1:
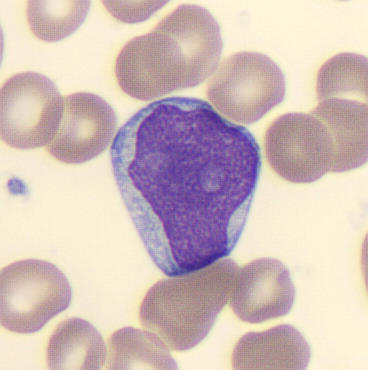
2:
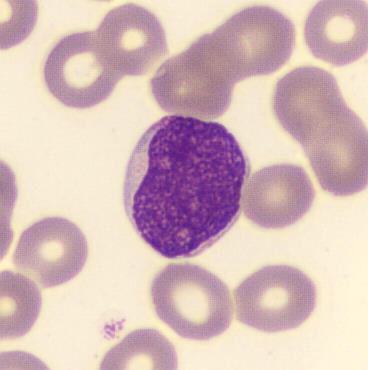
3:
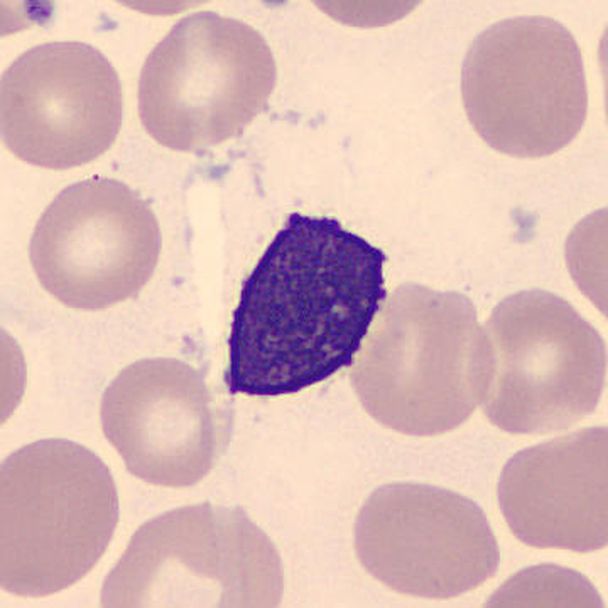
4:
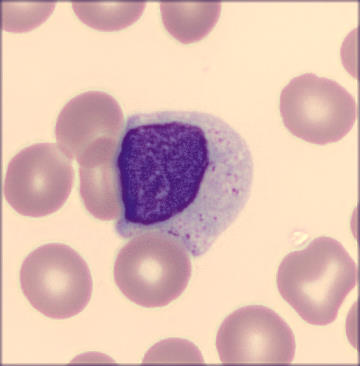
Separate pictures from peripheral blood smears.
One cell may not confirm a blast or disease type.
1: undifferentiated blast
2: myeloblast
3: lysed cell
4: large granular lymphocyte